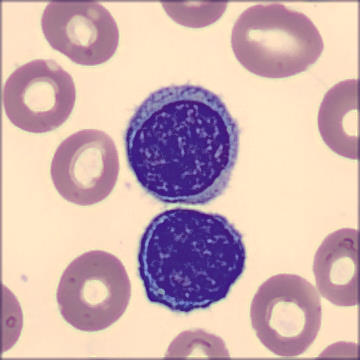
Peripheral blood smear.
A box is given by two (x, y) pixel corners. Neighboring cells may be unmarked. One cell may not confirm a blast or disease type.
(123, 81)-(242, 208): lymphocyte
(136, 205)-(247, 314): lymphocyte